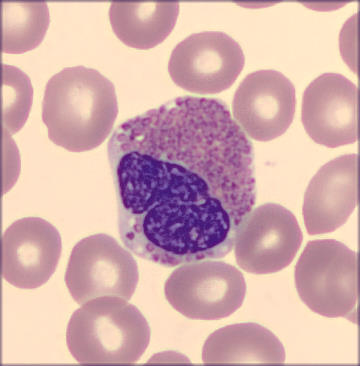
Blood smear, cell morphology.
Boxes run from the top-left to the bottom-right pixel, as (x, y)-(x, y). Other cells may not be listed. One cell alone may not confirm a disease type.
Eosinophil: (108, 95)-(257, 267)